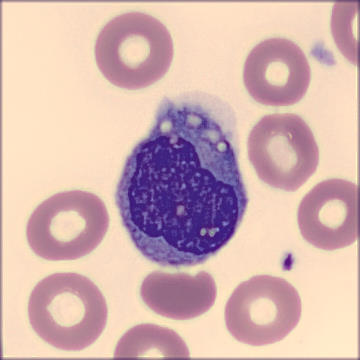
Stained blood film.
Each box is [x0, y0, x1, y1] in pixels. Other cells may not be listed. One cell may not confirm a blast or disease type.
Monocyte: [112, 100, 251, 269]